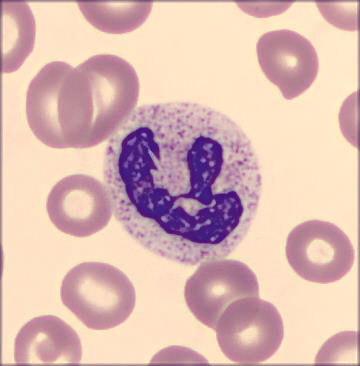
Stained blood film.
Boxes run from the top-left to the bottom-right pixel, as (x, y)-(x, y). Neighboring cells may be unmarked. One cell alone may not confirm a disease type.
(101, 100)-(263, 266): neutrophil